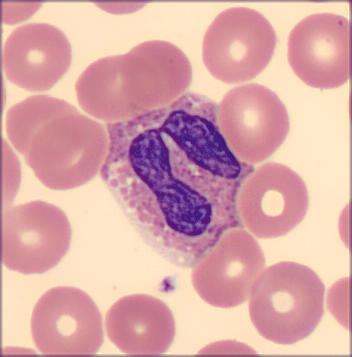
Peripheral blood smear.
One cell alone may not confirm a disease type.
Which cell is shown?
Eosinophil.